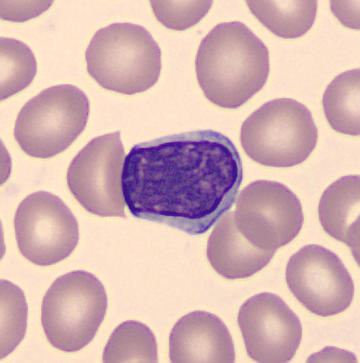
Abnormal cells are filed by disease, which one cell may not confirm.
Blood smear, cell morphology.
Chronic lymphocytic leukemia cell.